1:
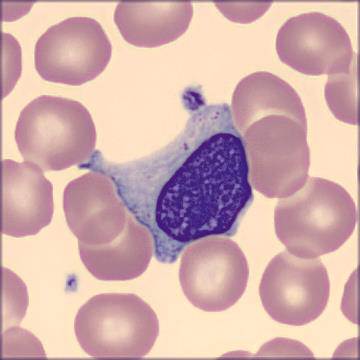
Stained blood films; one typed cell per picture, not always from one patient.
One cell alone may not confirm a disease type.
Large granular lymphocyte.
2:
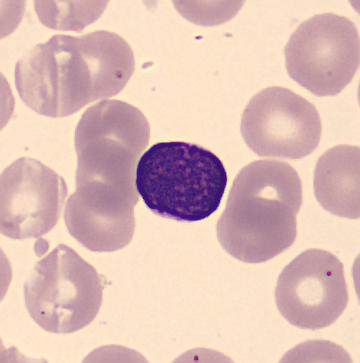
Follicular lymphoma cell.
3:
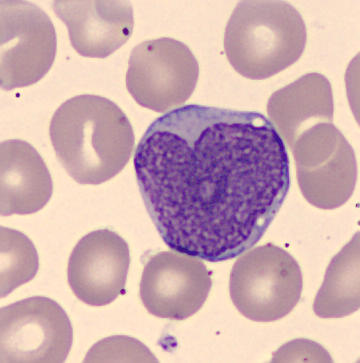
Mantle cell lymphoma cell.